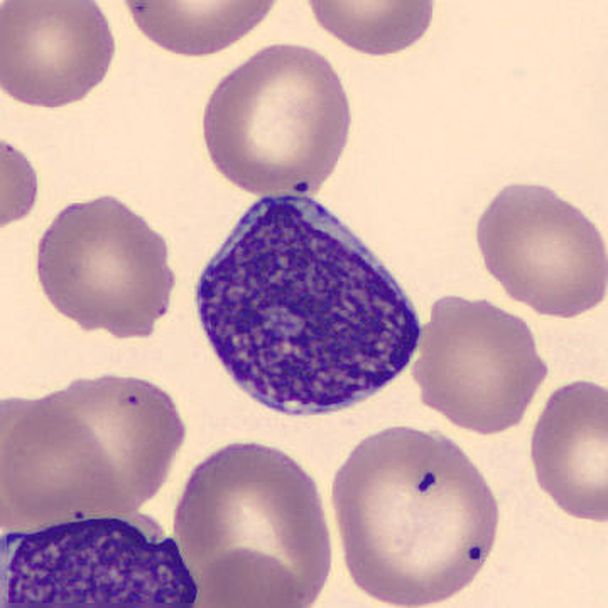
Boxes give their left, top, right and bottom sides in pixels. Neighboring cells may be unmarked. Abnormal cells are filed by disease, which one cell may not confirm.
Stained blood film.
Undifferentiated blast: left=192, top=190, right=423, bottom=421